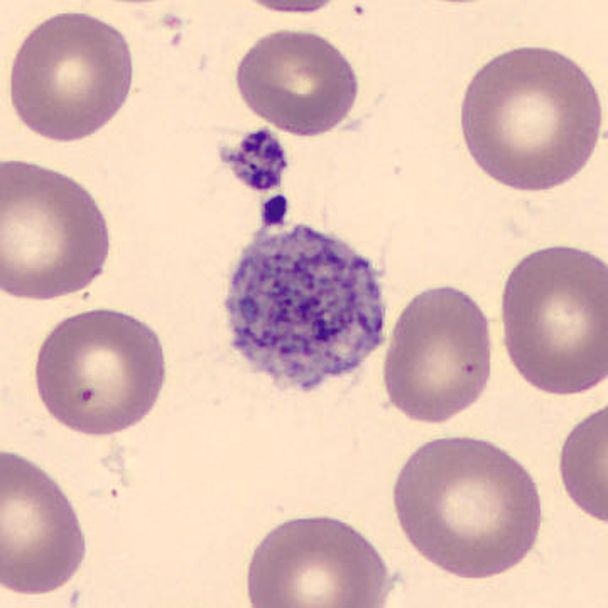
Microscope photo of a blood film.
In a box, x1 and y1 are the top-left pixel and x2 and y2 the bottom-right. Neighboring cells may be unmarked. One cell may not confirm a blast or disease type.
Giant platelet: x1=223 y1=223 x2=387 y2=395